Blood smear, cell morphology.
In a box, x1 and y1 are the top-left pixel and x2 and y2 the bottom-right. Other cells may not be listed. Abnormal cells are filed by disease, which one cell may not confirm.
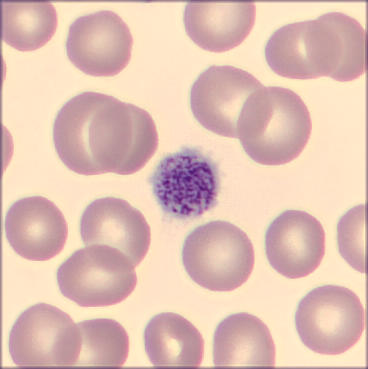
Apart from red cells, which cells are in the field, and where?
Giant platelet: x1=150 y1=147 x2=220 y2=220